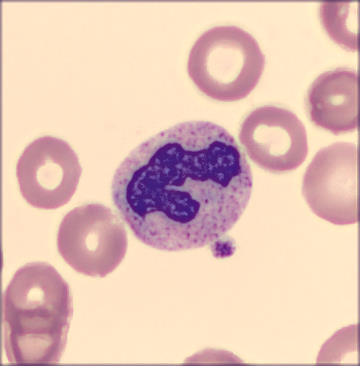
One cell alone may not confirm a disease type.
Stained blood film.
Classified as a neutrophil.